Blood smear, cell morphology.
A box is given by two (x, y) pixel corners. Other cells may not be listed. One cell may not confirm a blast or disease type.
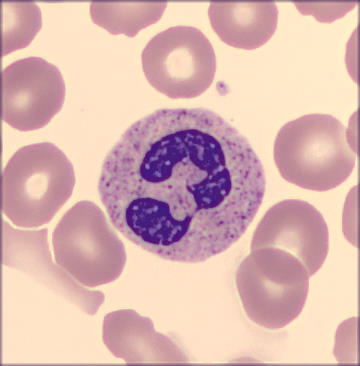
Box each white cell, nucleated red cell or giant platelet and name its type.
Neutrophil: (96, 105)-(266, 264)